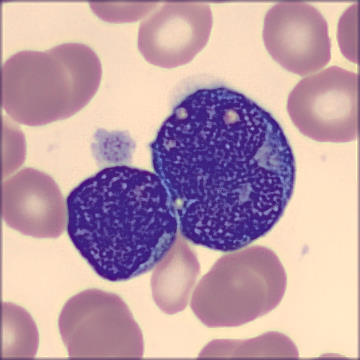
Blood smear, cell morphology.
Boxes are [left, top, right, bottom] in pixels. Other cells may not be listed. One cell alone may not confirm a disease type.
Myeloblast: [47, 144, 146, 293]
Myeloblast: [149, 81, 299, 252]